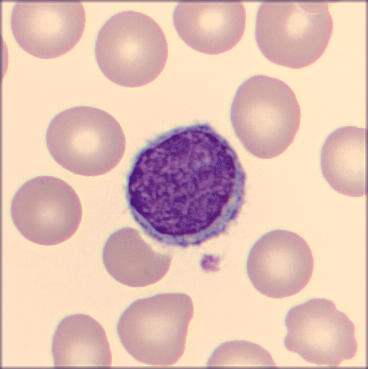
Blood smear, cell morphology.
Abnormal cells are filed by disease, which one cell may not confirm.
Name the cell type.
This is a marginal zone lymphoma cell.